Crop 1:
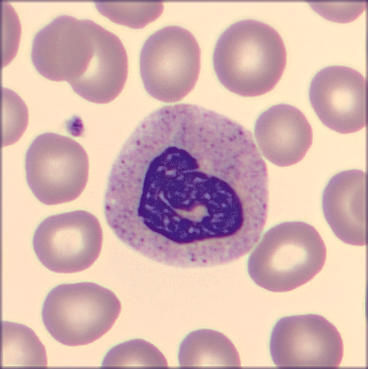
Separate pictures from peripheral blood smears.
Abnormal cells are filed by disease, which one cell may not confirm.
Neutrophil.
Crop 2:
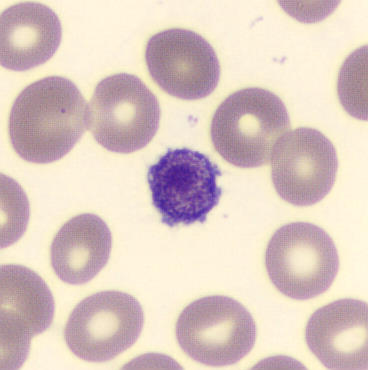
Giant platelet.